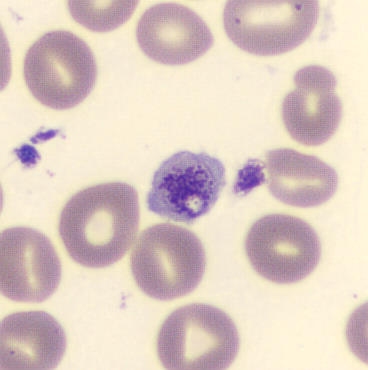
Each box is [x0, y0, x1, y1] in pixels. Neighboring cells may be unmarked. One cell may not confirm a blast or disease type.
Microscope photo of a blood film.
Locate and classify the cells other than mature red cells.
Giant platelet: [147, 148, 226, 222]